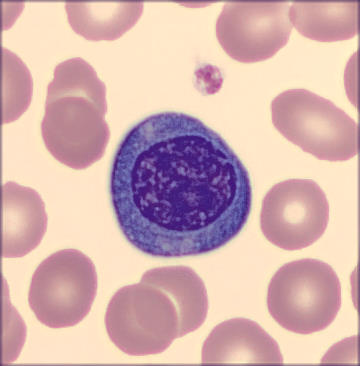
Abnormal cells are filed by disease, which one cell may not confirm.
Blood smear, cell morphology.
Classified as a hyperbasophilic/activated lymphocyte.